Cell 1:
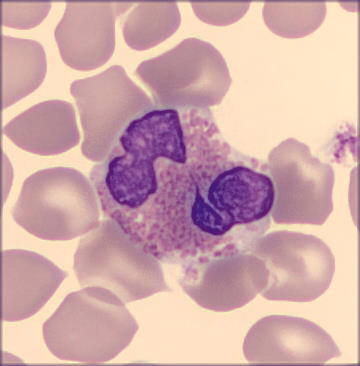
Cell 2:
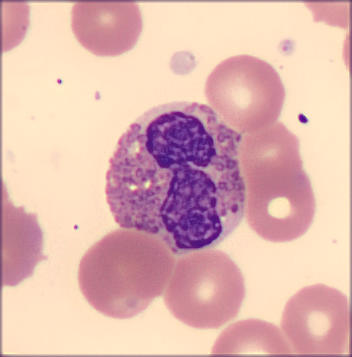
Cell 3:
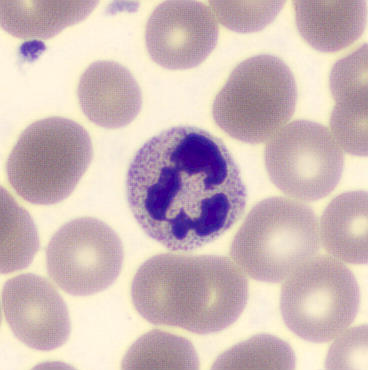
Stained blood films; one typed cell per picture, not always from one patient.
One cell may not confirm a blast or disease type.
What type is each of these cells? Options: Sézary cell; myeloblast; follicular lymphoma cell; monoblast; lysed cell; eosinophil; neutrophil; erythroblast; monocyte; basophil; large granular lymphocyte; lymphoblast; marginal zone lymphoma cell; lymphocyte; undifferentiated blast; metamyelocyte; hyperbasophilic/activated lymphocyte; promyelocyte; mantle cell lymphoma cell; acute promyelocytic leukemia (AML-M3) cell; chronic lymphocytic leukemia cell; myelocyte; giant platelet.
Cell 1: eosinophil
Cell 2: eosinophil
Cell 3: neutrophil